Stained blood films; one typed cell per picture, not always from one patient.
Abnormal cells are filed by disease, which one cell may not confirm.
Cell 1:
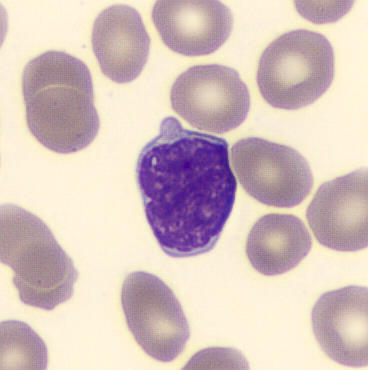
Lymphocyte.
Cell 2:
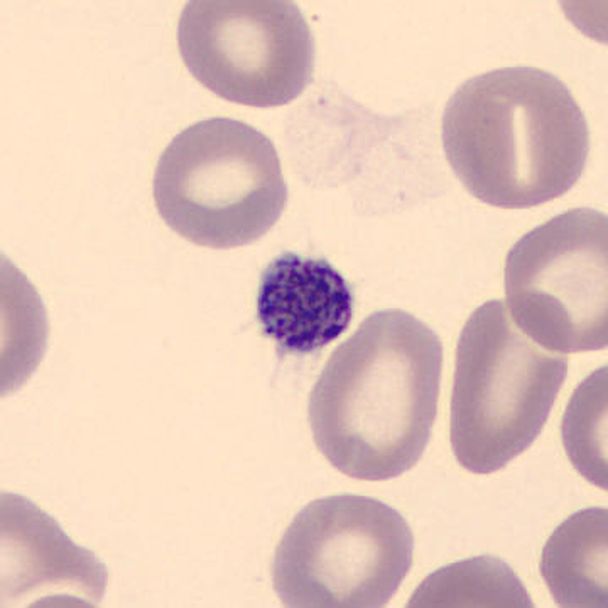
Giant platelet.